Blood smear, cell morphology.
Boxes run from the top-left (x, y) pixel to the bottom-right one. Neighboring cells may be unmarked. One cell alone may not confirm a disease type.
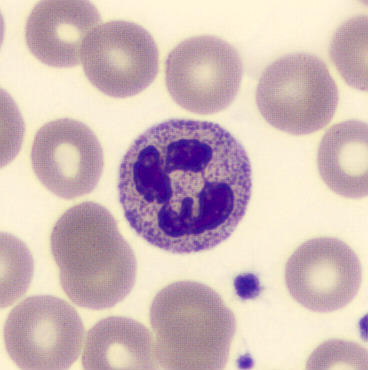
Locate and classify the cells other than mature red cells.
Neutrophil: (114, 116) to (256, 258)